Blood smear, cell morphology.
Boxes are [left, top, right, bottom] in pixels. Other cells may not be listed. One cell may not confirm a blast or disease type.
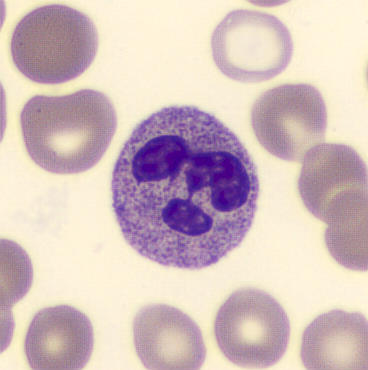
Neutrophil: [108, 103, 263, 272]